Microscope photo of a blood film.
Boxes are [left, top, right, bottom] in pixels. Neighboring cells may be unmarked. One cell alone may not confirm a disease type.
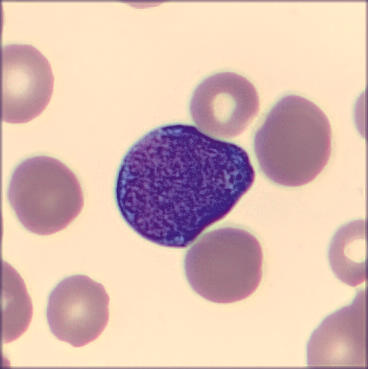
[111, 120, 253, 249]: myeloblast